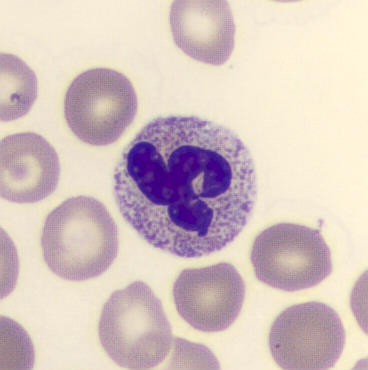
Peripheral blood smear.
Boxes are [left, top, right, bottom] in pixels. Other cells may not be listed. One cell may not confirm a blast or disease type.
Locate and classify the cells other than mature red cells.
Neutrophil: [111, 112, 261, 262]